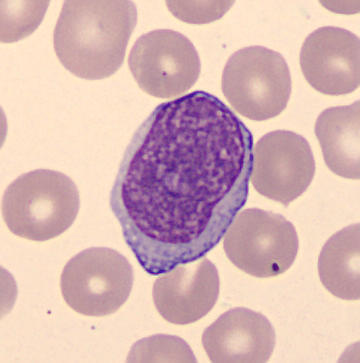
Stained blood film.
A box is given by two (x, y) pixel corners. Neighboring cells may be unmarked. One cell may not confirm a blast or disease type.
(110, 88)-(253, 277): mantle cell lymphoma cell